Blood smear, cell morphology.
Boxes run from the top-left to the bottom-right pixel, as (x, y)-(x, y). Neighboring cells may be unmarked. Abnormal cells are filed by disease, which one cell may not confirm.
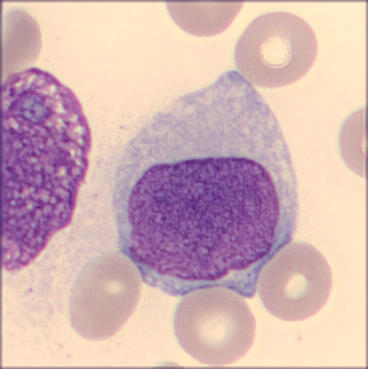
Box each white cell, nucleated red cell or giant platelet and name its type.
Lysed cell: (0, 75)-(91, 237)
Monoblast: (112, 69)-(296, 298)